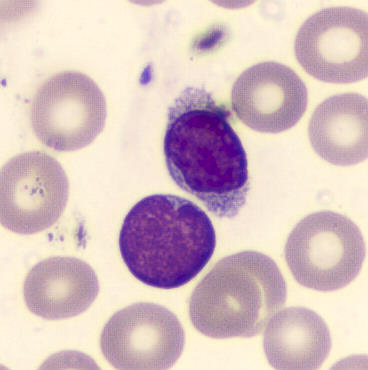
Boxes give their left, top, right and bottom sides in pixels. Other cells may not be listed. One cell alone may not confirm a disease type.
Microscope photo of a blood film.
Mantle cell lymphoma cell: left=117, top=191, right=217, bottom=289
Marginal zone lymphoma cell: left=143, top=71, right=264, bottom=194